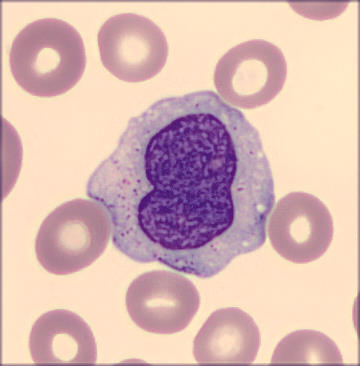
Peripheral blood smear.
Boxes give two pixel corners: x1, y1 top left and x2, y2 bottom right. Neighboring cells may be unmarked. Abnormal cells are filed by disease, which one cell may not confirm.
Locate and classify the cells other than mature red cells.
Monocyte: x1=90 y1=89 x2=271 y2=280